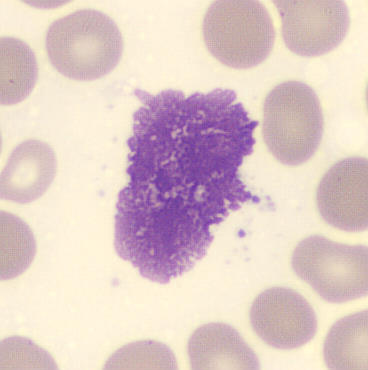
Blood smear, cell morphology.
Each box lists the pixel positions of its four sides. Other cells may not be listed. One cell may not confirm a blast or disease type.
Lysed cell: left=112, top=86, right=259, bottom=288